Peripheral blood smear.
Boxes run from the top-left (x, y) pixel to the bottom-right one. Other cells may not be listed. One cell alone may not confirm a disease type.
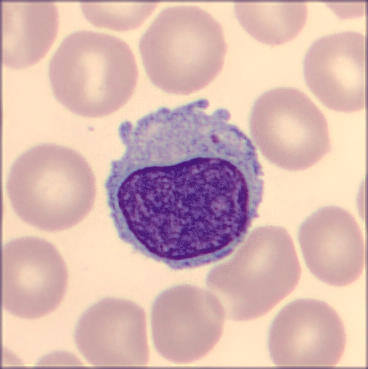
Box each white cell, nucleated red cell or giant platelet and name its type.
Marginal zone lymphoma cell: (104, 100) to (265, 271)